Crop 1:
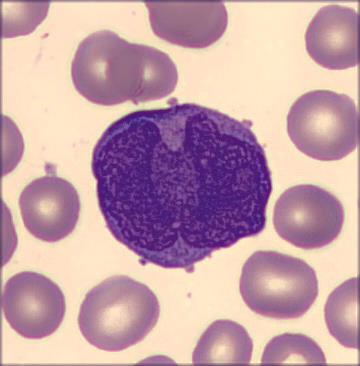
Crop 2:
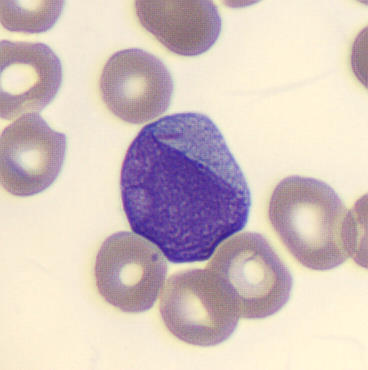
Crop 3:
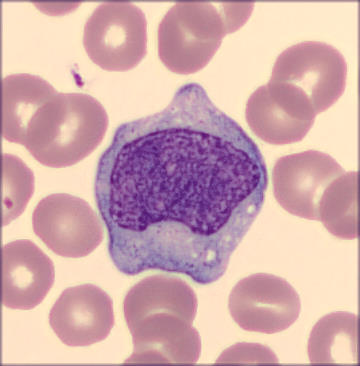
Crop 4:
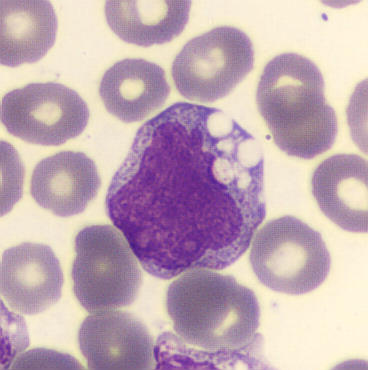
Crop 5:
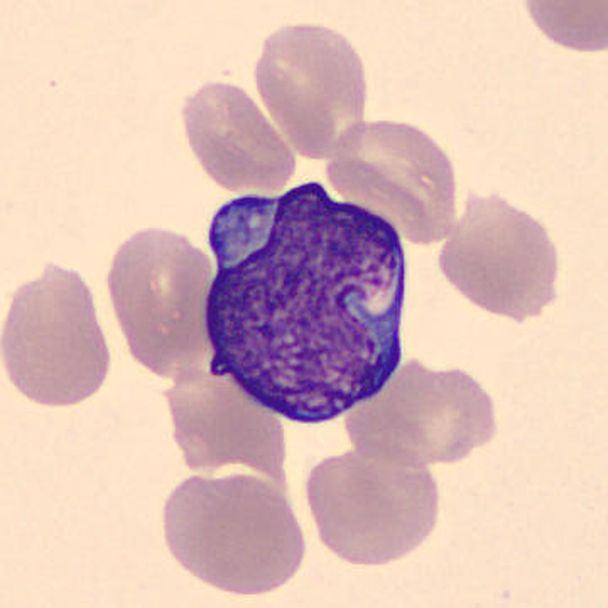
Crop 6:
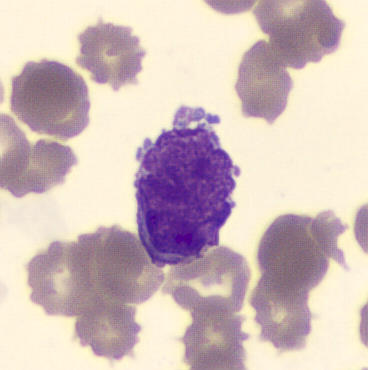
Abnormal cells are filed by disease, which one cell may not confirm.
Stained blood films; one typed cell per picture, not always from one patient.
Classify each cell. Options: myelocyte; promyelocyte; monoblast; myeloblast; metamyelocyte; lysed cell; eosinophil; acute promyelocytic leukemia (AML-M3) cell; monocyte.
Crop 1: acute promyelocytic leukemia (AML-M3) cell
Crop 2: myeloblast
Crop 3: monocyte
Crop 4: monoblast
Crop 5: monoblast
Crop 6: acute promyelocytic leukemia (AML-M3) cell